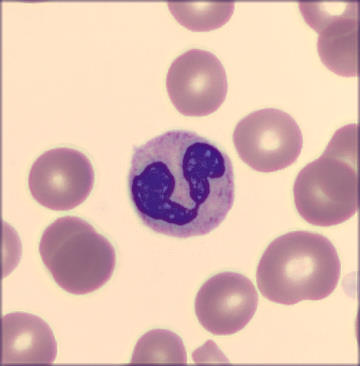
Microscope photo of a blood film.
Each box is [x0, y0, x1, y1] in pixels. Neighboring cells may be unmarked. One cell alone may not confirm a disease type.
Neutrophil: [126, 126, 235, 239]